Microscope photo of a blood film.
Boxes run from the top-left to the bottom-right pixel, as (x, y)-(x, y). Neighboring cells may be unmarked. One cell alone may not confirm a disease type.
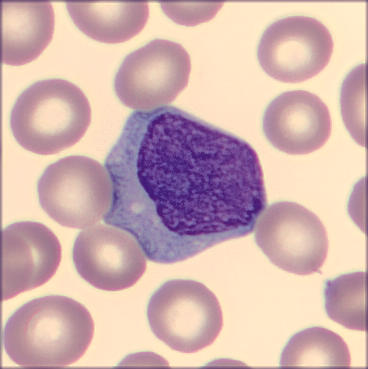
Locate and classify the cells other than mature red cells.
Myeloblast: (99, 101)-(266, 264)